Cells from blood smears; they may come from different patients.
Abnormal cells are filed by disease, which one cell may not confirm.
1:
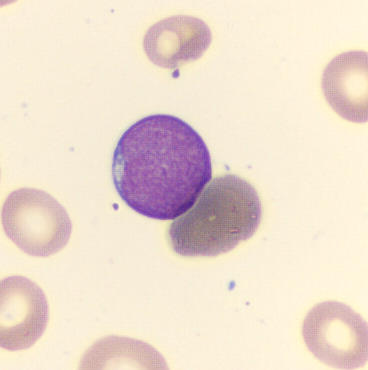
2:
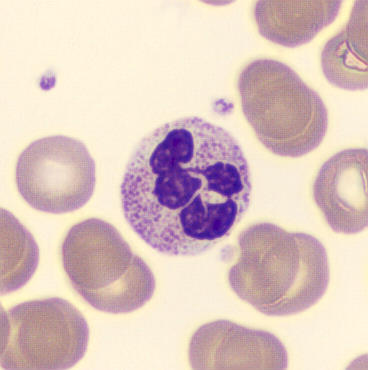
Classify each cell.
1: lymphoblast
2: neutrophil